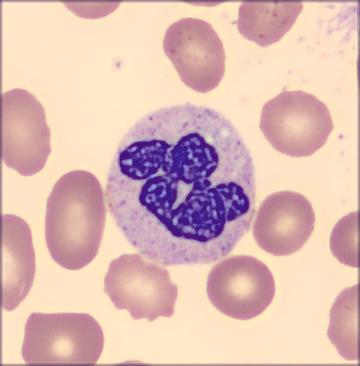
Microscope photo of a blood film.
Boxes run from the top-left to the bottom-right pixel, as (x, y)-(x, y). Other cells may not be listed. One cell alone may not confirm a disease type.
Neutrophil: (102, 102)-(257, 267)